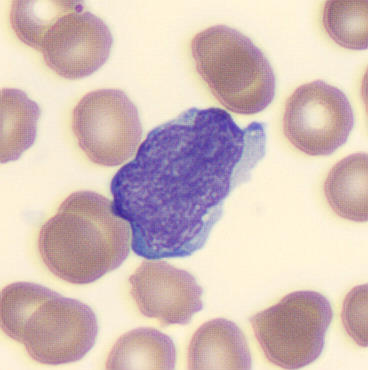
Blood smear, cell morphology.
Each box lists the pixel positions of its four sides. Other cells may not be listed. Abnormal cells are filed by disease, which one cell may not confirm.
Lymphoblast: left=108, top=102, right=270, bottom=264